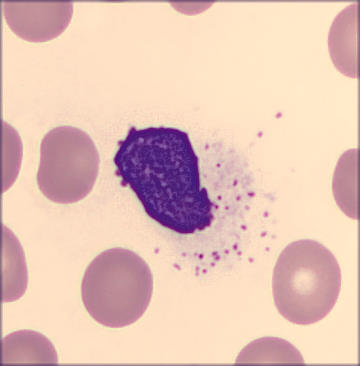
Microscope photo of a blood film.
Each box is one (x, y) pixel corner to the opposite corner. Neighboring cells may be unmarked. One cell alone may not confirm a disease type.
Lysed cell: (113, 124) to (209, 234)